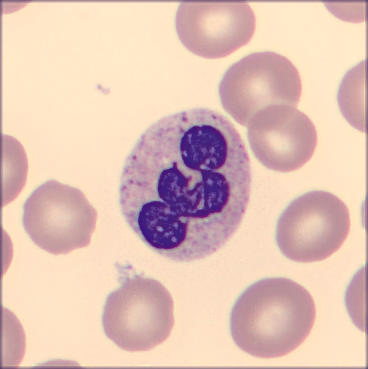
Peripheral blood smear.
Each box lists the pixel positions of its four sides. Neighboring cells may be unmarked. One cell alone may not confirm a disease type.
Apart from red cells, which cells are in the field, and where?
Neutrophil: left=117, top=104, right=254, bottom=262